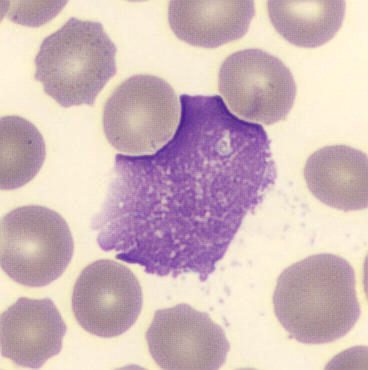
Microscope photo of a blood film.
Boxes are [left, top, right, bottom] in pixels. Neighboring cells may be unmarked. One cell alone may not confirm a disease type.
Lysed cell: [92, 93, 280, 280]